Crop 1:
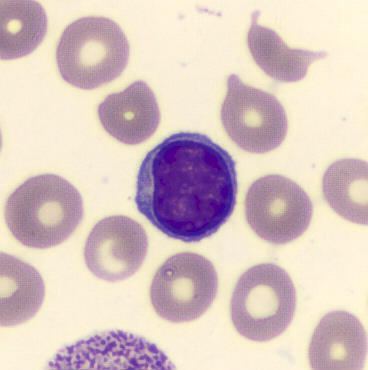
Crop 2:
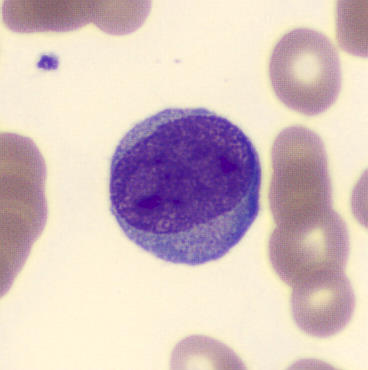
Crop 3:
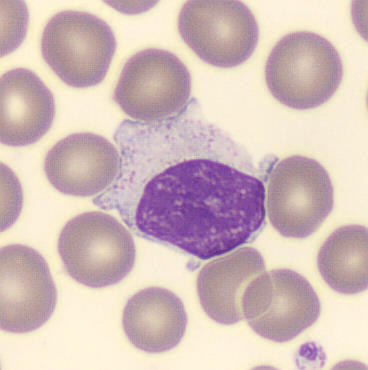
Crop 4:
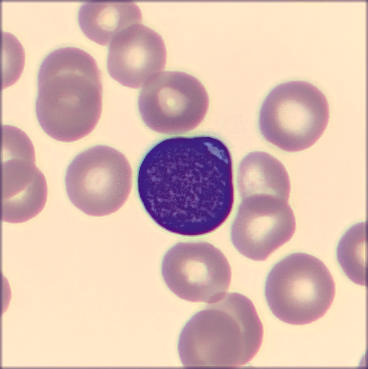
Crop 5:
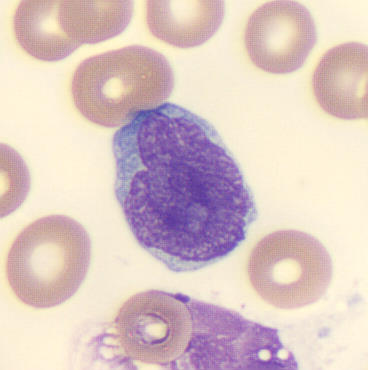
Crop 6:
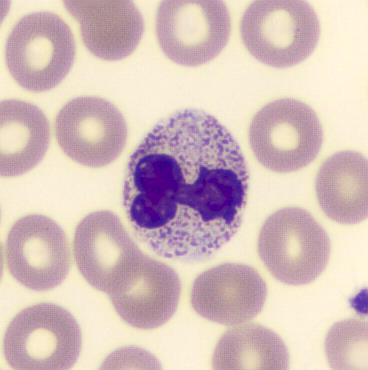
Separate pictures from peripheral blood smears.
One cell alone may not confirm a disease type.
Crop 1: lymphocyte
Crop 2: monoblast
Crop 3: large granular lymphocyte
Crop 4: lymphoblast
Crop 5: lymphoblast
Crop 6: neutrophil